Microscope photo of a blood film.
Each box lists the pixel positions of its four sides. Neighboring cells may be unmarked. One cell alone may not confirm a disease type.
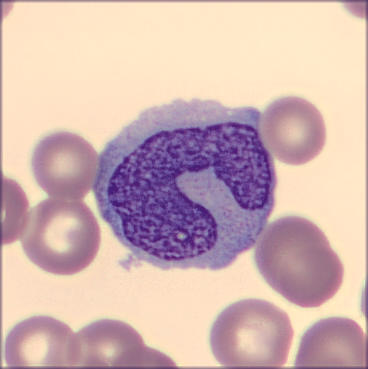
Monocyte: left=91, top=96, right=279, bottom=274